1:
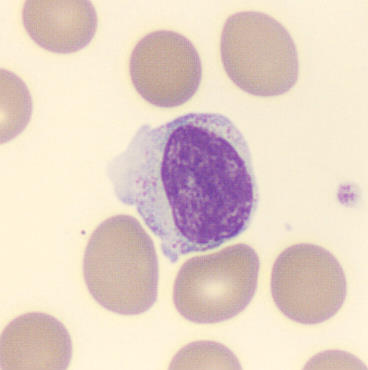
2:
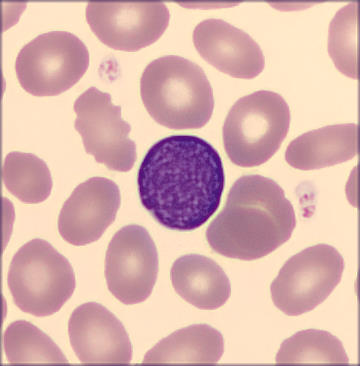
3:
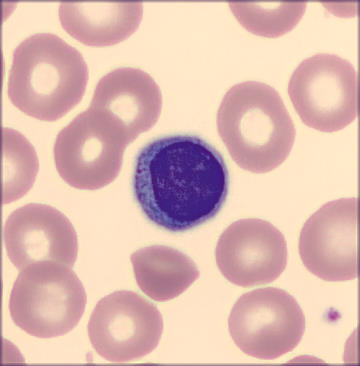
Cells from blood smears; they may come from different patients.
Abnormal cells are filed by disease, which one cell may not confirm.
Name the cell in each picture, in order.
1: large granular lymphocyte
2: lymphoblast
3: lymphocyte